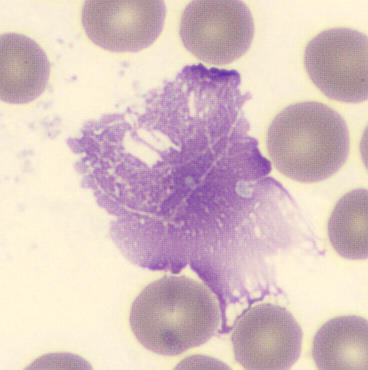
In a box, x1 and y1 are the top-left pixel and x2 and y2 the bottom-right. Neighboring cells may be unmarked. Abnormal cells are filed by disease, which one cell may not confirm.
Blood smear, cell morphology.
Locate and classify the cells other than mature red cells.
Lysed cell: x1=71 y1=71 x2=272 y2=264